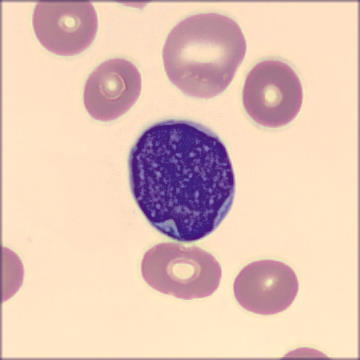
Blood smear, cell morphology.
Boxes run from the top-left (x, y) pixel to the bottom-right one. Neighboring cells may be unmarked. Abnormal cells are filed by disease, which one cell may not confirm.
(126, 116) to (238, 242): lymphoblast